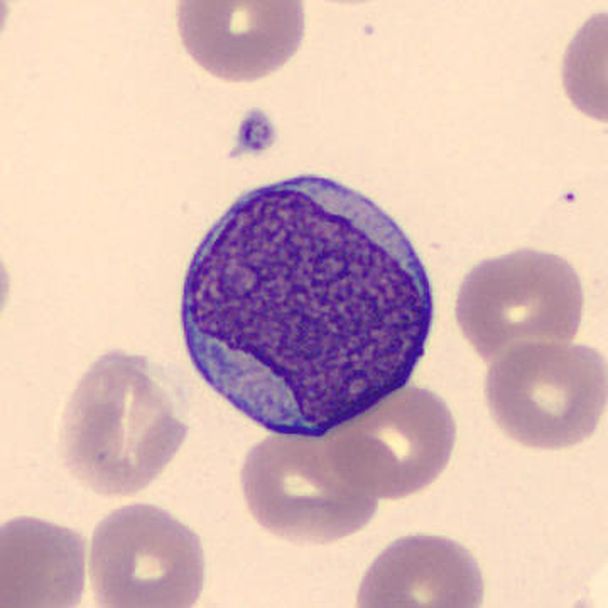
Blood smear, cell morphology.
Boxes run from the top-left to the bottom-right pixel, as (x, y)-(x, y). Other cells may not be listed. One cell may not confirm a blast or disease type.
Monoblast: (177, 175)-(437, 439)